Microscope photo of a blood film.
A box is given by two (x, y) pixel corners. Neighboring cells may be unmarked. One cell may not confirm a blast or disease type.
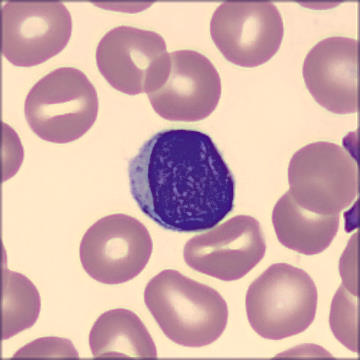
(127, 125)-(237, 233): chronic lymphocytic leukemia cell